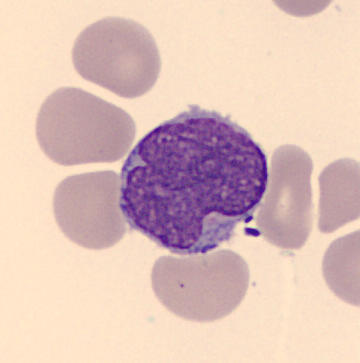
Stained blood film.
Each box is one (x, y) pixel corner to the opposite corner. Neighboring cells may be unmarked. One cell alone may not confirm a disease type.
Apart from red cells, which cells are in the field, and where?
Mantle cell lymphoma cell: (117, 104) to (268, 256)